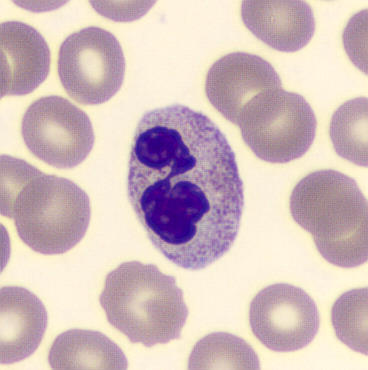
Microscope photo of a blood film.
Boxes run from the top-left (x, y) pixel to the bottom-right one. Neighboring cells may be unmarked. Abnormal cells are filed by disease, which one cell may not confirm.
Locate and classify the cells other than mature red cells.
Neutrophil: (124, 103) to (247, 270)